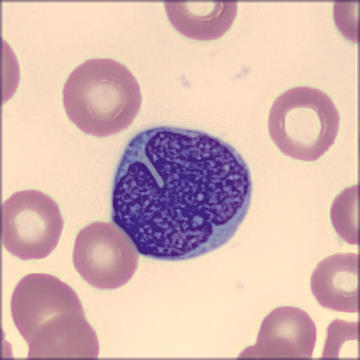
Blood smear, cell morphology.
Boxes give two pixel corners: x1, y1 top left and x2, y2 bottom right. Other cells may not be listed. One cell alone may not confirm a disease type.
Undifferentiated blast: x1=107 y1=121 x2=254 y2=262